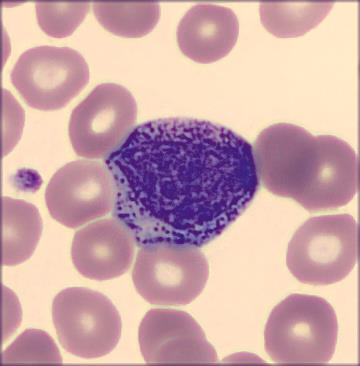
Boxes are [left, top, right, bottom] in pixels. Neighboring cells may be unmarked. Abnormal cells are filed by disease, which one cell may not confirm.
Microscope photo of a blood film.
[103, 114, 259, 253]: myelocyte